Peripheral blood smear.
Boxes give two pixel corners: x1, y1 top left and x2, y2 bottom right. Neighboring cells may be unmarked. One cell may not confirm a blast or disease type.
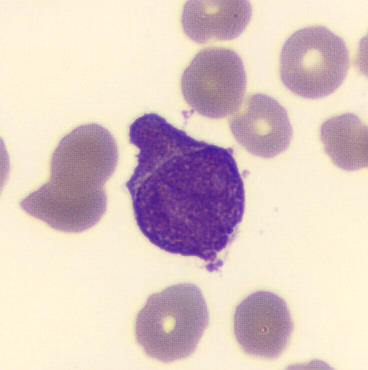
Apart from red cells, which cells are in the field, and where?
Acute promyelocytic leukemia (AML-M3) cell: x1=125 y1=113 x2=247 y2=263